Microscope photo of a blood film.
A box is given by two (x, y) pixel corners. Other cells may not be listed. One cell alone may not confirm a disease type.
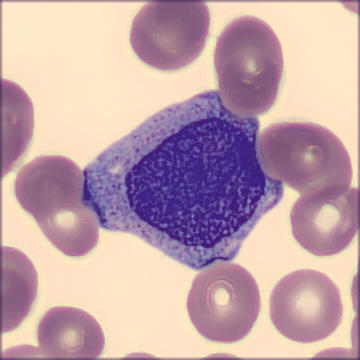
Acute promyelocytic leukemia (AML-M3) cell: (81, 90)-(282, 272)